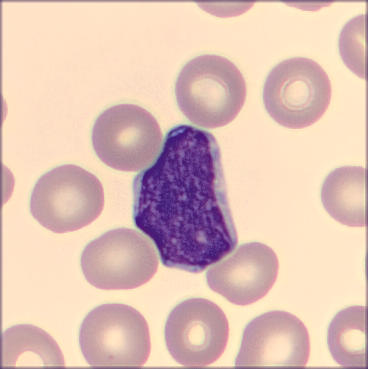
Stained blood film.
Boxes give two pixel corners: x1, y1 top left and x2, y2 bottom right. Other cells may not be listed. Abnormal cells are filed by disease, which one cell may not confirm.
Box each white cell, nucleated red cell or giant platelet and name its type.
Chronic lymphocytic leukemia cell: x1=129 y1=122 x2=237 y2=274